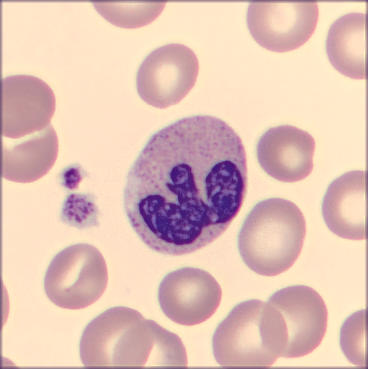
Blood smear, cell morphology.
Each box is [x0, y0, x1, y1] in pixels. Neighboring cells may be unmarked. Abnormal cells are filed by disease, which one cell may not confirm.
Neutrophil: [122, 115, 249, 258]